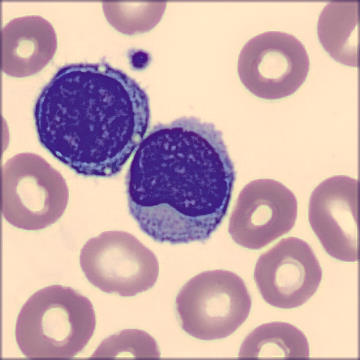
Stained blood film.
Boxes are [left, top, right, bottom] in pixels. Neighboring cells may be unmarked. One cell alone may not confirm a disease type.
Lymphocyte: [33, 58, 149, 179]
Lymphocyte: [125, 115, 237, 245]